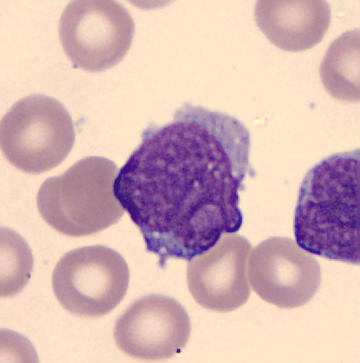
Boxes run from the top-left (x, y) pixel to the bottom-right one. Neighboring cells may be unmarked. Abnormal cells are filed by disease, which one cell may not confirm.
Blood smear, cell morphology.
(112, 104) to (253, 263): lymphoblast